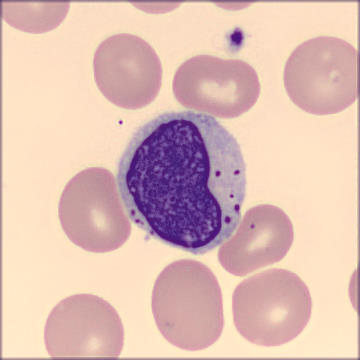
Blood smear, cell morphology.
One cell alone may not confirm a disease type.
This is a large granular lymphocyte.